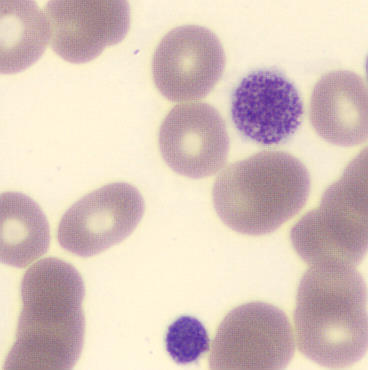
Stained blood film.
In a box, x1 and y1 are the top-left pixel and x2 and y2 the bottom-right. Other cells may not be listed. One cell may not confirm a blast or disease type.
x1=152 y1=292 x2=210 y2=370: giant platelet
x1=228 y1=65 x2=304 y2=146: giant platelet